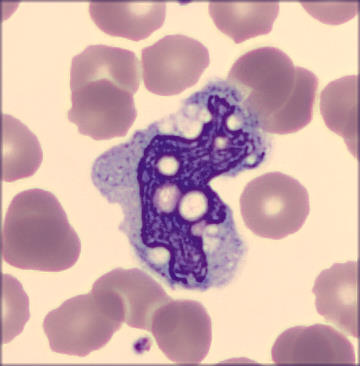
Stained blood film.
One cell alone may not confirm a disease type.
Cell type: monocyte.